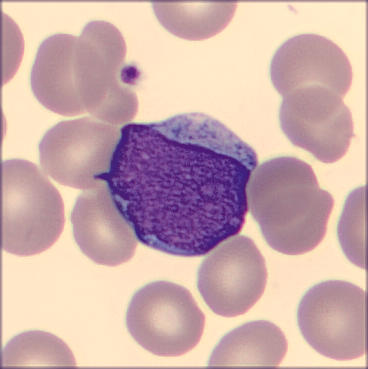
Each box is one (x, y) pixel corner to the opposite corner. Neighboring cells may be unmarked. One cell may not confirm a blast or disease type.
Stained blood film.
Myeloblast: (104, 109) to (257, 258)